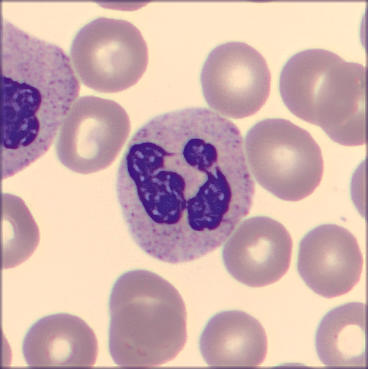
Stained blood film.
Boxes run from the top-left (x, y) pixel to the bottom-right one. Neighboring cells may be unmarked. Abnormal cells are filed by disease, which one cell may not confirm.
(114, 107) to (255, 265): neutrophil